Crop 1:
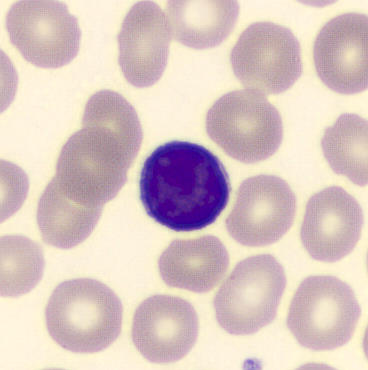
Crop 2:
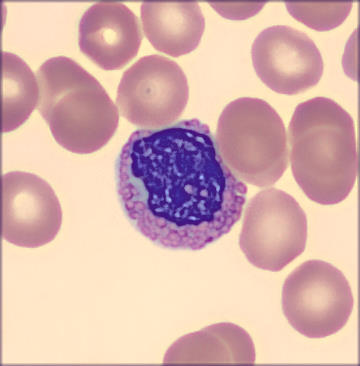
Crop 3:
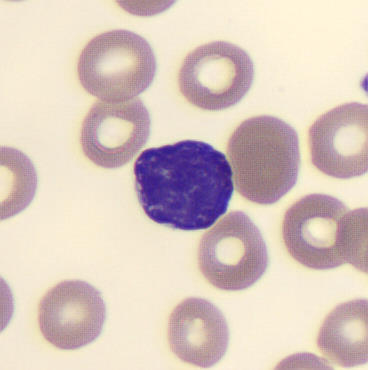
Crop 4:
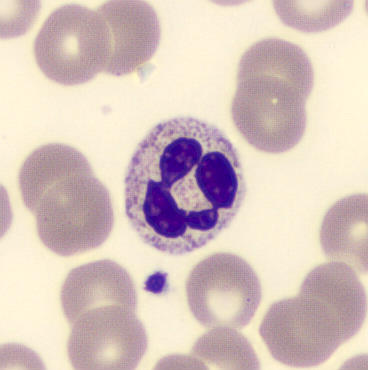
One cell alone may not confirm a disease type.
Cells from blood smears; they may come from different patients.
Crop 1: chronic lymphocytic leukemia cell
Crop 2: eosinophil
Crop 3: lymphoblast
Crop 4: neutrophil